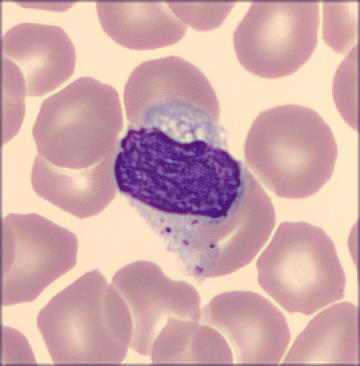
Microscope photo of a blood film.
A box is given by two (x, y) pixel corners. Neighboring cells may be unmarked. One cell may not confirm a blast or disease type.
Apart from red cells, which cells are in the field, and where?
Large granular lymphocyte: (112, 102)-(274, 280)